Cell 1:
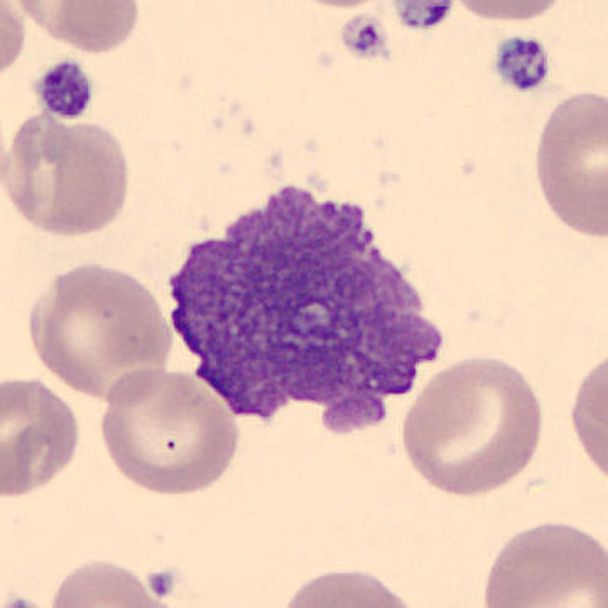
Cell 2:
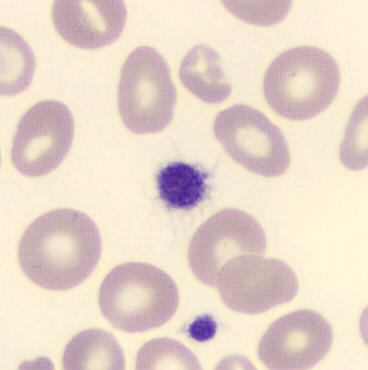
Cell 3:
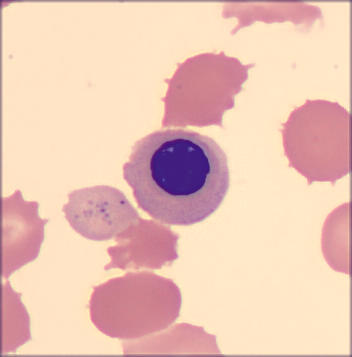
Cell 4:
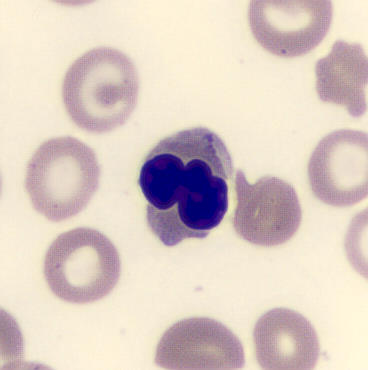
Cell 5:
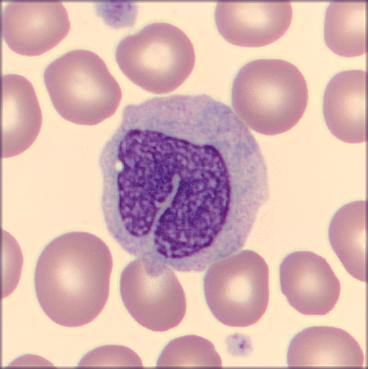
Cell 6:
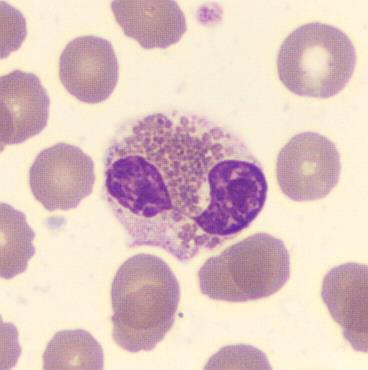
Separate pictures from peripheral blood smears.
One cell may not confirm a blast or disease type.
Cell 1: lysed cell
Cell 2: giant platelet
Cell 3: erythroblast
Cell 4: erythroblast
Cell 5: monocyte
Cell 6: eosinophil